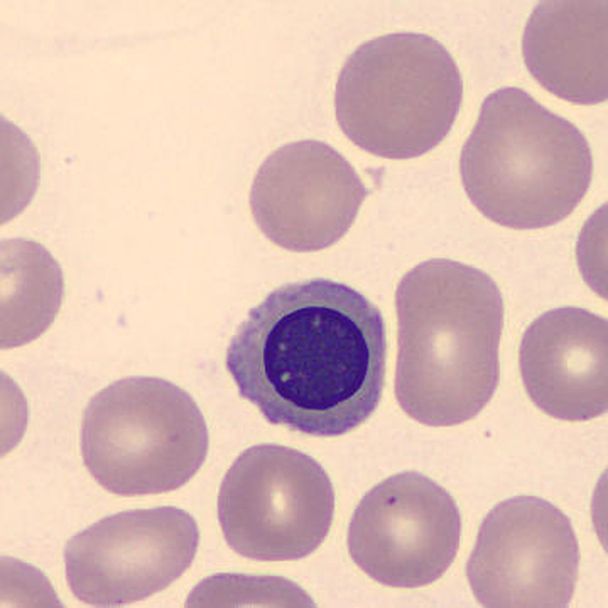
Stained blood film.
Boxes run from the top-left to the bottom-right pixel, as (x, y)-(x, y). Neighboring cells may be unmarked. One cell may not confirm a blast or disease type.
Erythroblast: (227, 273)-(389, 438)